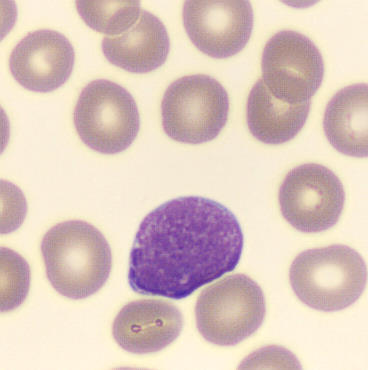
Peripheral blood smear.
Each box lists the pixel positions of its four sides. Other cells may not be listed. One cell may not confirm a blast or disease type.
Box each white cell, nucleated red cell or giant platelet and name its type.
Lymphoblast: left=125, top=192, right=246, bottom=299